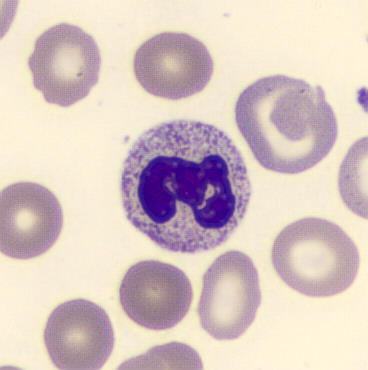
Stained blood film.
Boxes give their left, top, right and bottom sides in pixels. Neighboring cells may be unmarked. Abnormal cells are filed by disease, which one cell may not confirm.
left=117, top=116, right=256, bottom=257: neutrophil